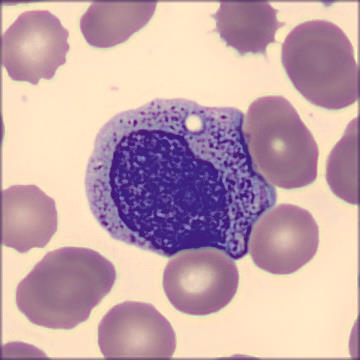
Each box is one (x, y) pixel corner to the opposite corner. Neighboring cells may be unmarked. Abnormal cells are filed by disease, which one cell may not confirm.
Microscope photo of a blood film.
Acute promyelocytic leukemia (AML-M3) cell: (83, 95) to (272, 262)